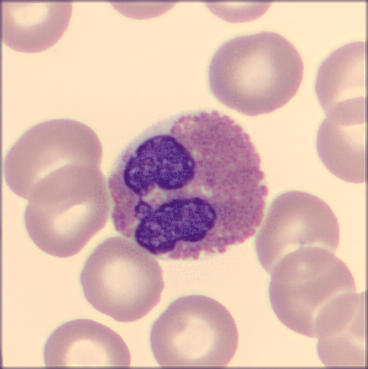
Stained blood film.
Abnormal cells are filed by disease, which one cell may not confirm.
Eosinophil.